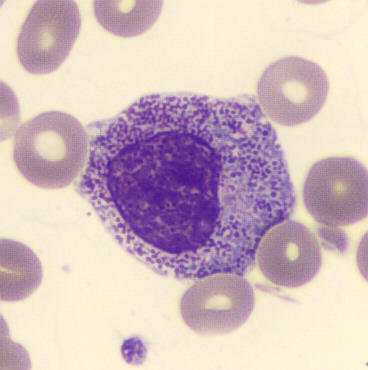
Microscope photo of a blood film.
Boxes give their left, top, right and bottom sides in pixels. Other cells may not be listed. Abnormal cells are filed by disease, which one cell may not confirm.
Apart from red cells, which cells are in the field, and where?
Promyelocyte: left=79, top=85, right=293, bottom=282